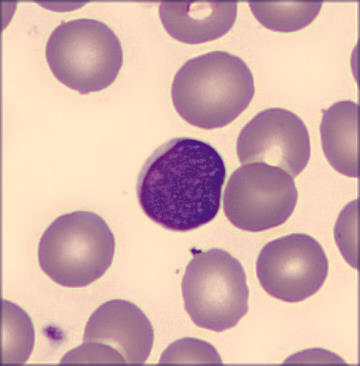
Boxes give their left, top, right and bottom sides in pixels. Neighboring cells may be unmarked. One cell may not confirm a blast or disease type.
Stained blood film.
Follicular lymphoma cell: left=135, top=135, right=226, bottom=233